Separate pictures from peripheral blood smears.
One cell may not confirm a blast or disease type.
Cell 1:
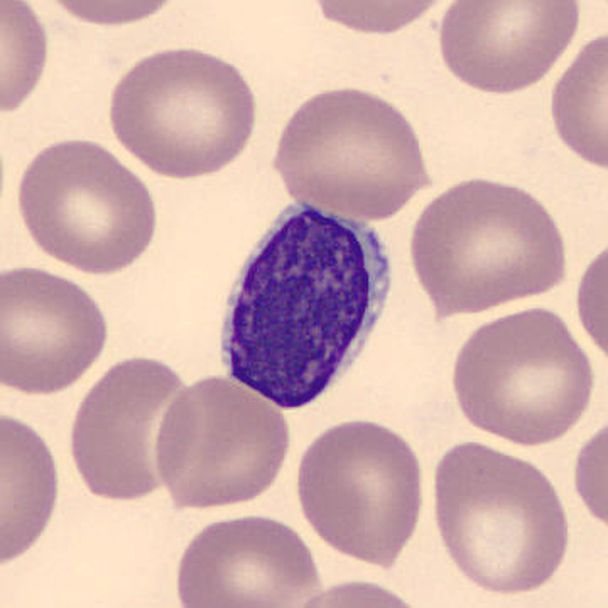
Chronic lymphocytic leukemia cell.
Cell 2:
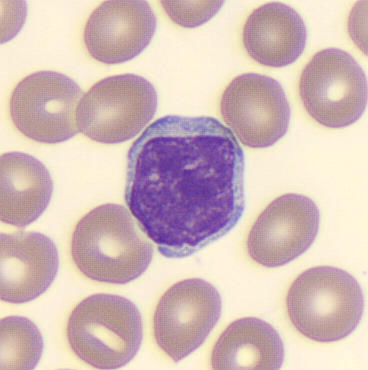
Chronic lymphocytic leukemia cell.
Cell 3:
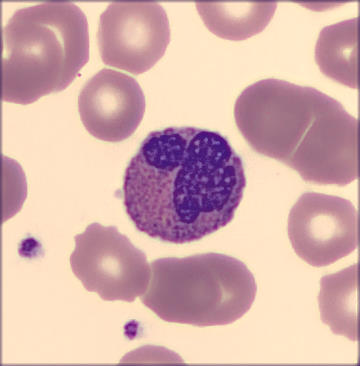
Eosinophil.